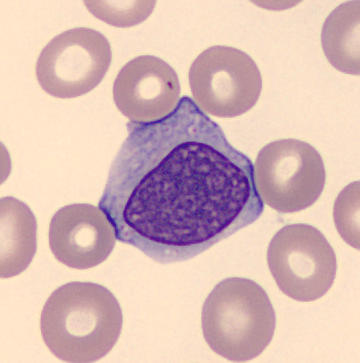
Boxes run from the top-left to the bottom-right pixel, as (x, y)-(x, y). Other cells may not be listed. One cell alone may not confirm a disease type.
Microscope photo of a blood film.
Hyperbasophilic/activated lymphocyte: (98, 99)-(264, 264)